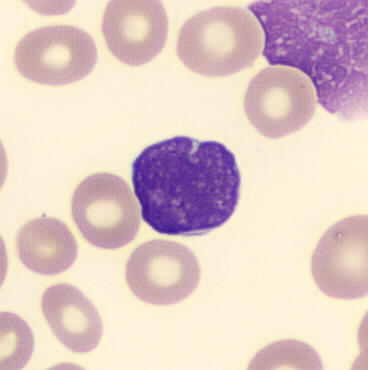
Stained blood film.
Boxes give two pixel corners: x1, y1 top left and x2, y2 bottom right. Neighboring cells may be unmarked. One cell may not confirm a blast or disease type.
x1=129 y1=132 x2=243 y2=238: mantle cell lymphoma cell
x1=236 y1=5 x2=368 y2=118: lysed cell